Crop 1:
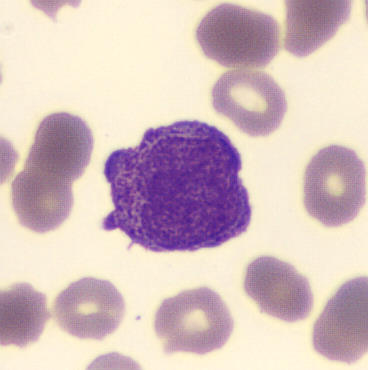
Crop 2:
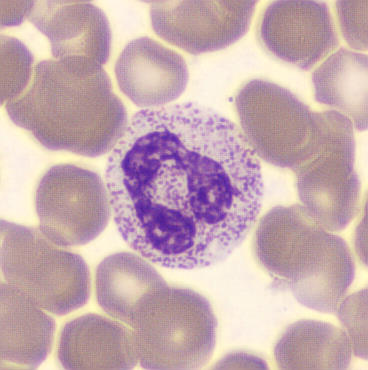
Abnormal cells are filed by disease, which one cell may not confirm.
Separate pictures from peripheral blood smears.
Crop 1: acute promyelocytic leukemia (AML-M3) cell
Crop 2: neutrophil